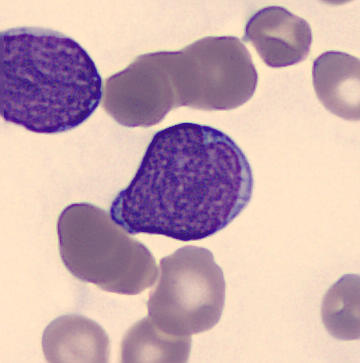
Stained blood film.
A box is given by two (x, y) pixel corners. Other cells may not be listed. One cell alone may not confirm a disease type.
Lymphoblast: (0, 33)-(100, 132)
Lymphoblast: (111, 119)-(256, 243)